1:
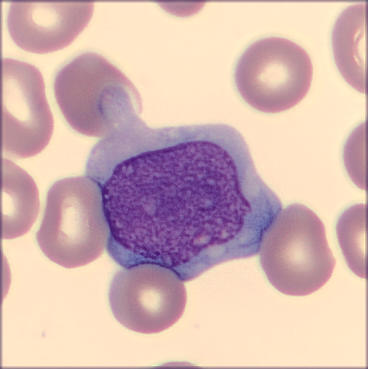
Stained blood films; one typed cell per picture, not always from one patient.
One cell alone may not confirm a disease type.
Monoblast.
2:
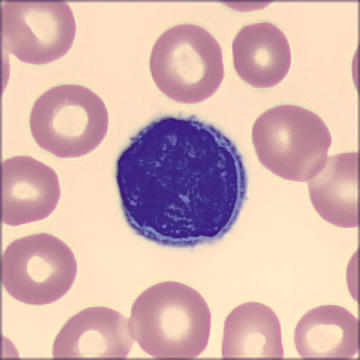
Sézary cell.
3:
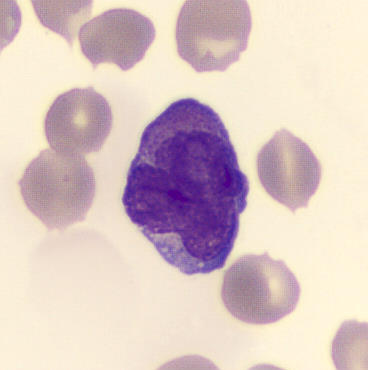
Acute promyelocytic leukemia (AML-M3) cell.
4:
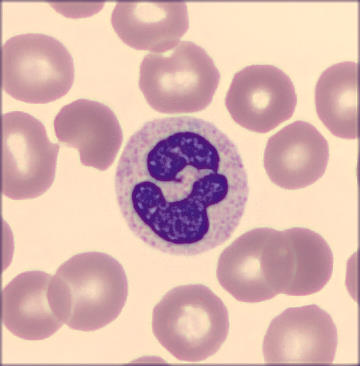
Neutrophil.